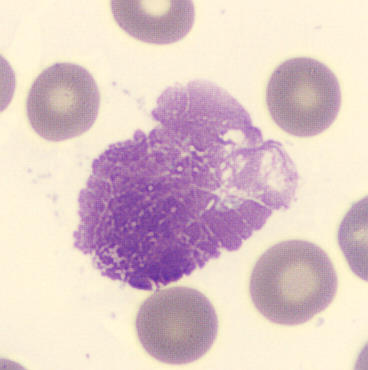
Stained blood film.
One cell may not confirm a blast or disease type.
Lysed cell.